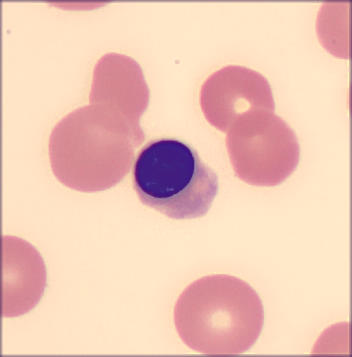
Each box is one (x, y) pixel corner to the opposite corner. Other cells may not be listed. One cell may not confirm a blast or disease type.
Stained blood film.
Erythroblast: (131, 137) to (217, 219)